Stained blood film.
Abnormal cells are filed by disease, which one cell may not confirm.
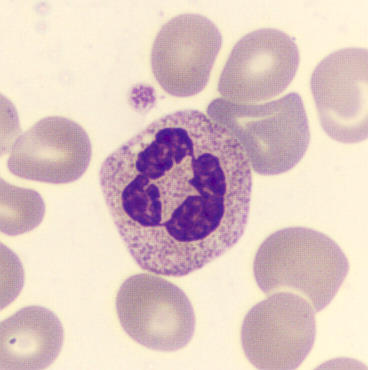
Neutrophil.